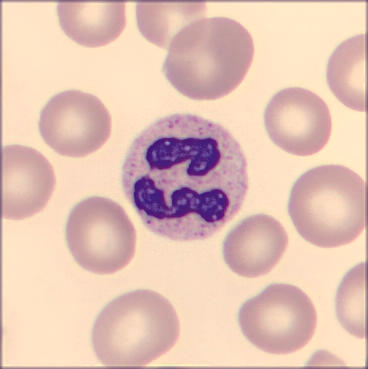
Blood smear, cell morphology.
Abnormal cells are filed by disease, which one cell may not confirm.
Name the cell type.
Neutrophil.